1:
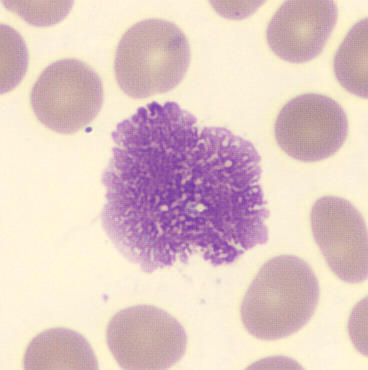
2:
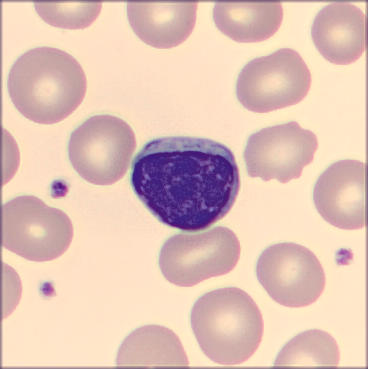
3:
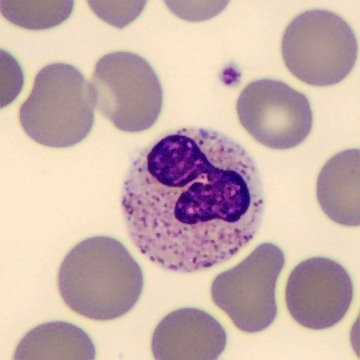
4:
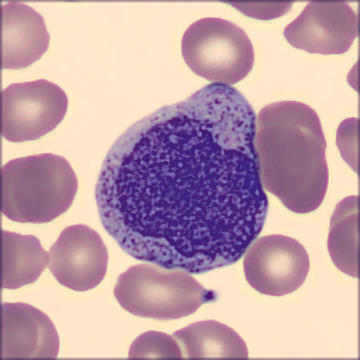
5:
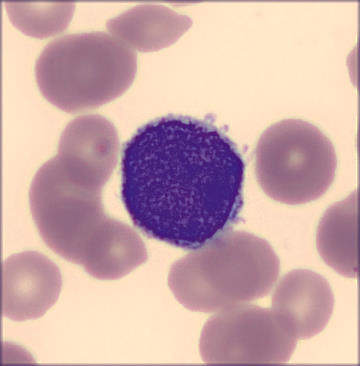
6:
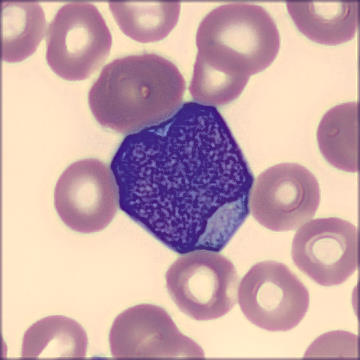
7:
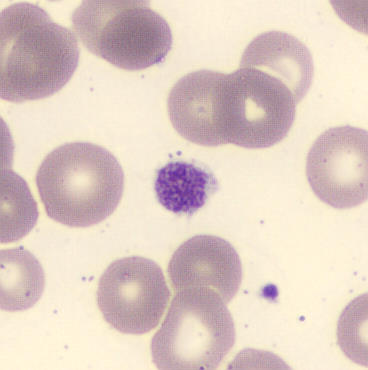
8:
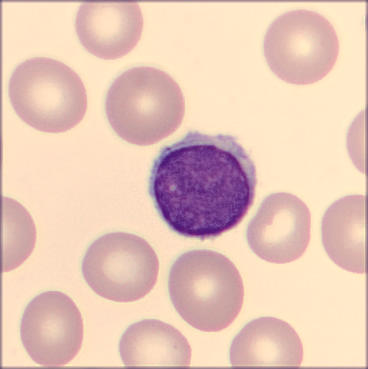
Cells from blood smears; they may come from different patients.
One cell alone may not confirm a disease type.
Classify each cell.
1: lysed cell
2: chronic lymphocytic leukemia cell
3: neutrophil
4: acute promyelocytic leukemia (AML-M3) cell
5: acute promyelocytic leukemia (AML-M3) cell
6: myeloblast
7: giant platelet
8: marginal zone lymphoma cell